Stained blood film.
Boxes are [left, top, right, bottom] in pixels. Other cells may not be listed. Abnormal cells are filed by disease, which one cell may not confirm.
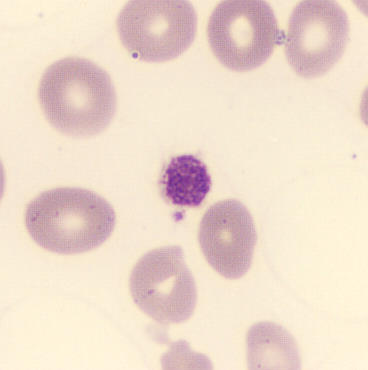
[141, 140, 218, 217]: giant platelet